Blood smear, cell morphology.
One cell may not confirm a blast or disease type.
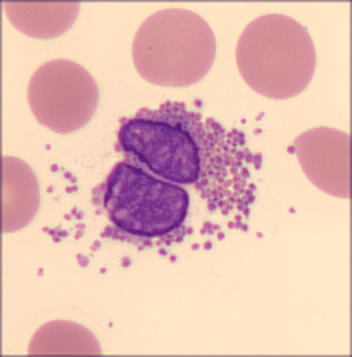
Eosinophil.